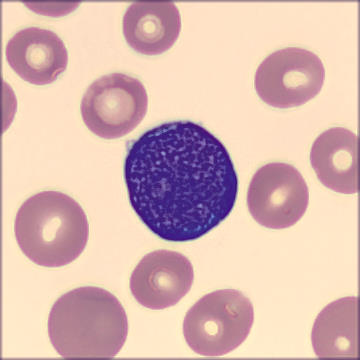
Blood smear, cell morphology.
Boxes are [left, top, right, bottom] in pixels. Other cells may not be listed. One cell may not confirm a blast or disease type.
Lymphoblast: [122, 118, 240, 243]